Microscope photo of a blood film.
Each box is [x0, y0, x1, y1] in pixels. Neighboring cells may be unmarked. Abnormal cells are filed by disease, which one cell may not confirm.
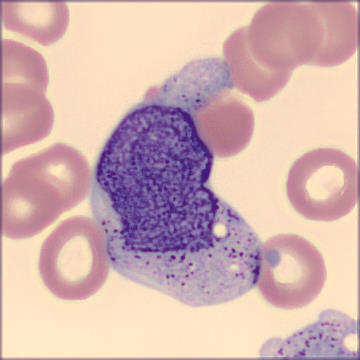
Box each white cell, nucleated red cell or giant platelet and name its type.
Monoblast: [89, 60, 259, 313]